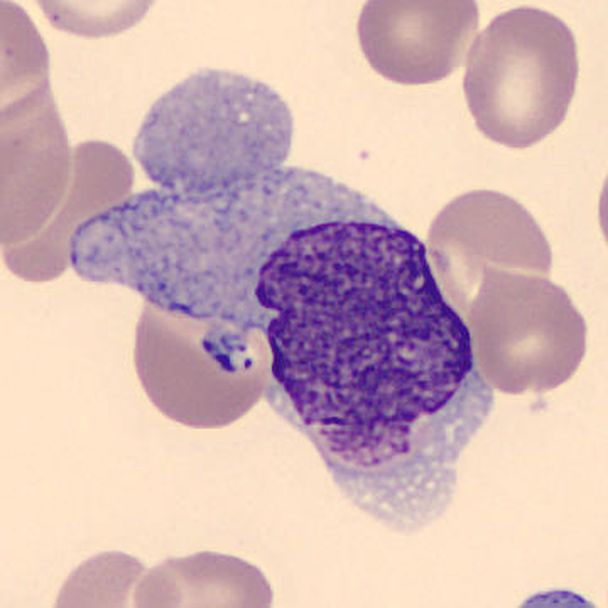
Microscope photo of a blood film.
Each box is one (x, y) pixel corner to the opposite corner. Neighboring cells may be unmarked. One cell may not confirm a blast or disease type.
(76, 140) to (383, 513): monoblast